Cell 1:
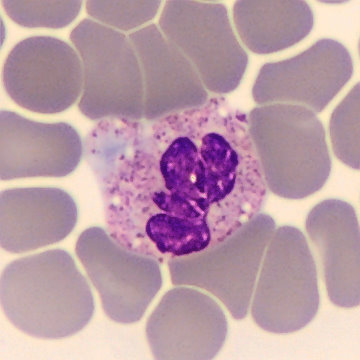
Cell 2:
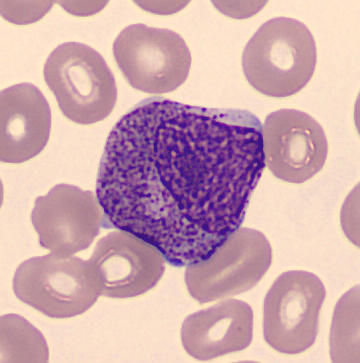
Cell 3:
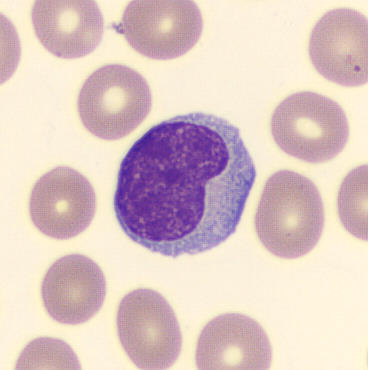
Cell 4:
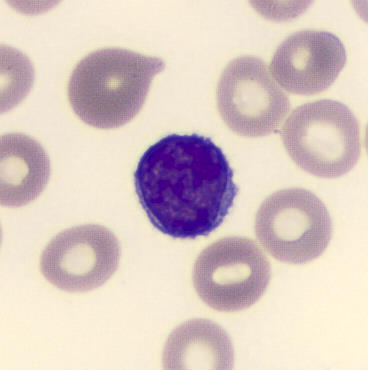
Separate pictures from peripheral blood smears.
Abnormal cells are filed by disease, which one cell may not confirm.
Cell 1: neutrophil
Cell 2: promyelocyte
Cell 3: hyperbasophilic/activated lymphocyte
Cell 4: lymphocyte